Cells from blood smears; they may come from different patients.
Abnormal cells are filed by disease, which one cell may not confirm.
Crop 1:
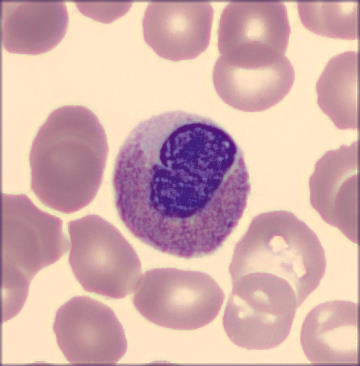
Eosinophil.
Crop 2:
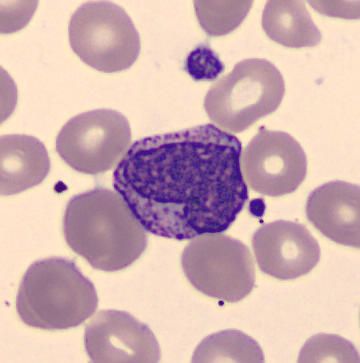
Metamyelocyte.